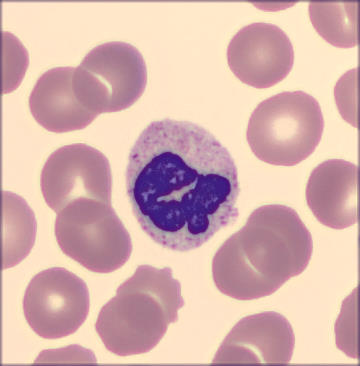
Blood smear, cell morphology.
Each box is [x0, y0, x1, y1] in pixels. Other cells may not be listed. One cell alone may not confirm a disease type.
Neutrophil: [125, 117, 240, 254]